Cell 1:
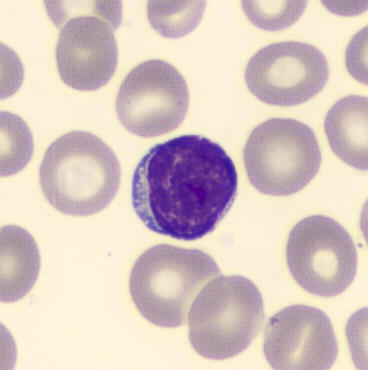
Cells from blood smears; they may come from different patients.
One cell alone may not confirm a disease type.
Chronic lymphocytic leukemia cell.
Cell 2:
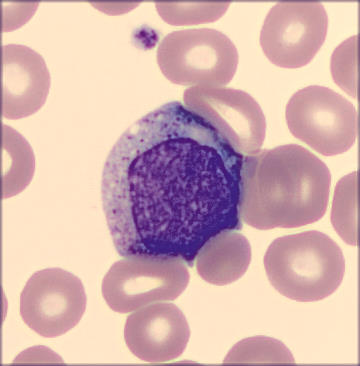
Myelocyte.
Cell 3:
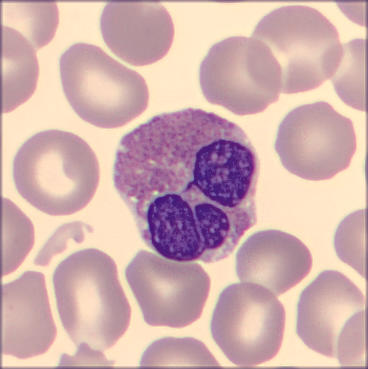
Eosinophil.
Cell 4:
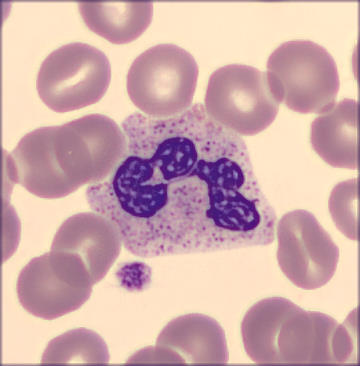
Neutrophil.